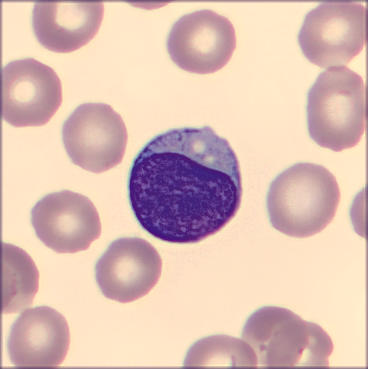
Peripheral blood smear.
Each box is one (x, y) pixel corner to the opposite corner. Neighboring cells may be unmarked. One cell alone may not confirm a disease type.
Lymphocyte: (126, 124) to (243, 244)